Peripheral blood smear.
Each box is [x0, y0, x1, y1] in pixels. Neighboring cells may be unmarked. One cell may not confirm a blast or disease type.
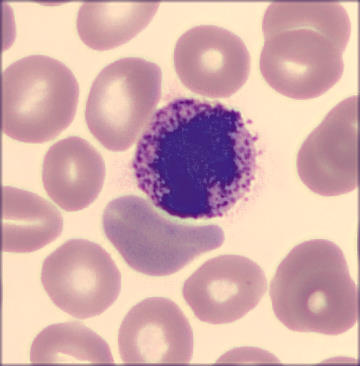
Basophil: [130, 96, 259, 221]